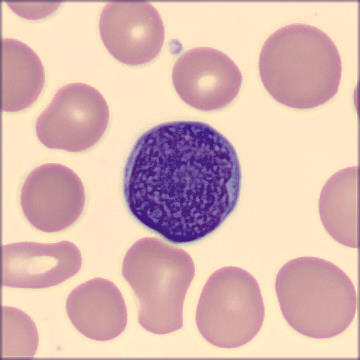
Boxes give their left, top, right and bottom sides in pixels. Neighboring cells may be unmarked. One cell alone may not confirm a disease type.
Microscope photo of a blood film.
Undifferentiated blast: left=121, top=118, right=244, bottom=244